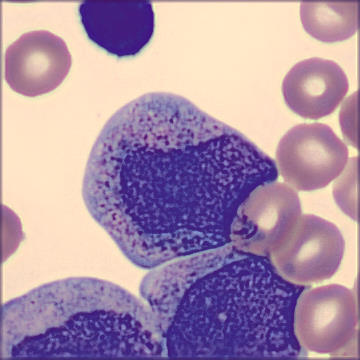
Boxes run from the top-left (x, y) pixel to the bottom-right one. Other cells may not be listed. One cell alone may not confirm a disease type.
Microscope photo of a blood film.
Acute promyelocytic leukemia (AML-M3) cell: (0, 258) to (126, 360)
Acute promyelocytic leukemia (AML-M3) cell: (84, 90) to (274, 277)
Acute promyelocytic leukemia (AML-M3) cell: (134, 251) to (321, 350)
3 cells are marked: acute promyelocytic leukemia (AML-M3) cell (3).